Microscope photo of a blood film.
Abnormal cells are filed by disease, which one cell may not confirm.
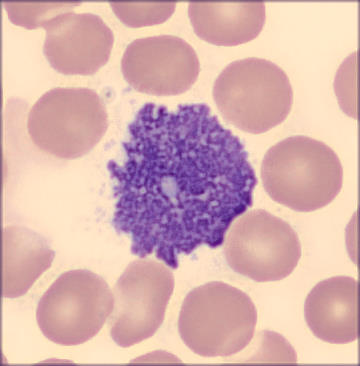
This is a lysed cell.